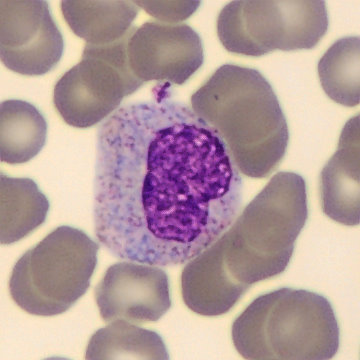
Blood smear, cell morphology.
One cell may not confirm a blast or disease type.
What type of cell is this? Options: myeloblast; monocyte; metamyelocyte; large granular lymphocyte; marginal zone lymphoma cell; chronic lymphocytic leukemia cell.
This is a metamyelocyte.